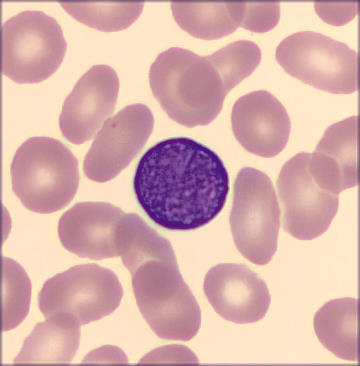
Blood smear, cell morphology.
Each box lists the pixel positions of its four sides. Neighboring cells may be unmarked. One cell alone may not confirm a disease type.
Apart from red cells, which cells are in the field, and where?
Lymphoblast: left=132, top=135, right=229, bottom=231